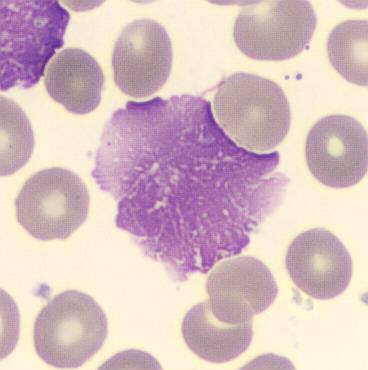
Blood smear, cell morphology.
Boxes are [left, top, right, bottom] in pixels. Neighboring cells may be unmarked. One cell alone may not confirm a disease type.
Lysed cell: [91, 91, 285, 285]